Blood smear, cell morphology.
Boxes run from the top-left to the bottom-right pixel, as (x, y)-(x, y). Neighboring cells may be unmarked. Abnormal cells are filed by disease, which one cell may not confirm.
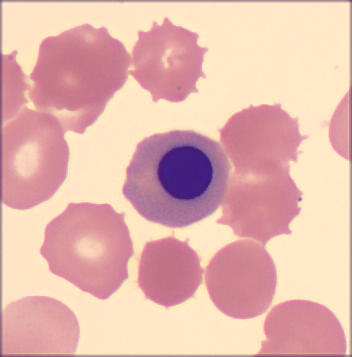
(122, 128)-(230, 229): erythroblast